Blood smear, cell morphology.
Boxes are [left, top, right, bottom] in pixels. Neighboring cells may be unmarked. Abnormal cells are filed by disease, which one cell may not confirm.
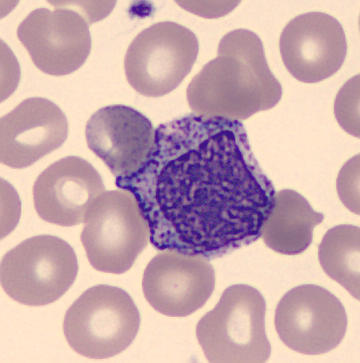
[115, 113, 275, 260]: myelocyte